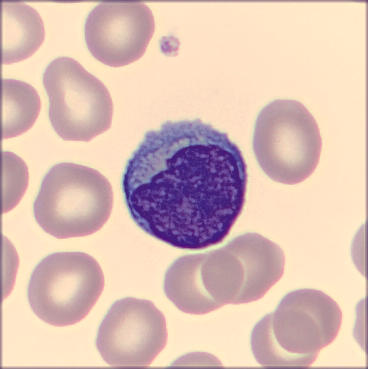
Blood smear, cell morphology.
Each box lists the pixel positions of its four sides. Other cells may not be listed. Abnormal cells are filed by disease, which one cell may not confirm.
Lymphocyte: left=121, top=117, right=250, bottom=250